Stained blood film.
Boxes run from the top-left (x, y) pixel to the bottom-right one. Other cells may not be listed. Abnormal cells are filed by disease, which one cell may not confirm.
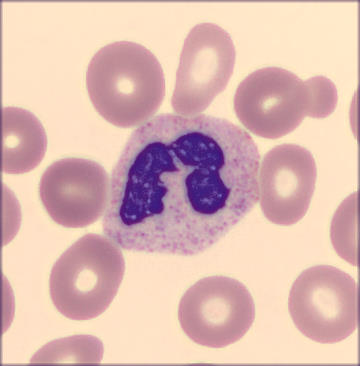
Neutrophil: (101, 112) to (261, 258)